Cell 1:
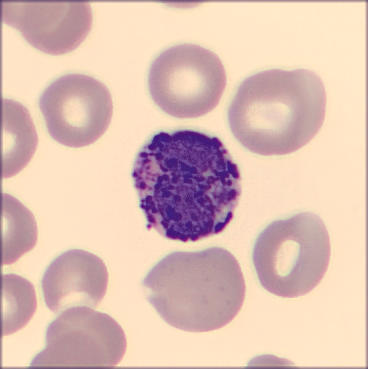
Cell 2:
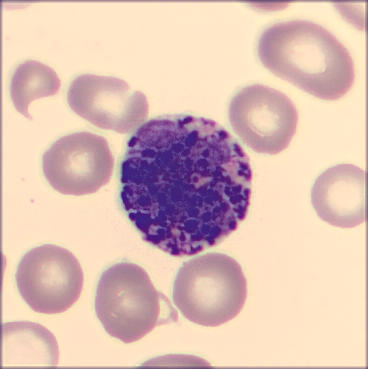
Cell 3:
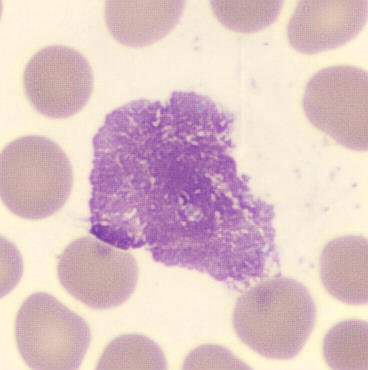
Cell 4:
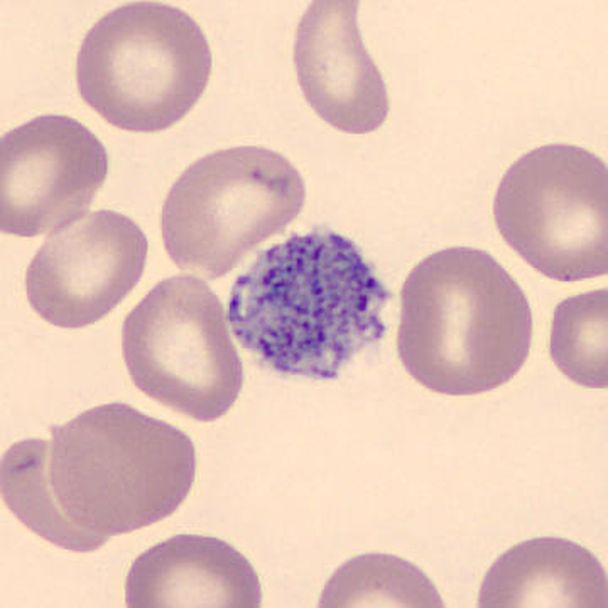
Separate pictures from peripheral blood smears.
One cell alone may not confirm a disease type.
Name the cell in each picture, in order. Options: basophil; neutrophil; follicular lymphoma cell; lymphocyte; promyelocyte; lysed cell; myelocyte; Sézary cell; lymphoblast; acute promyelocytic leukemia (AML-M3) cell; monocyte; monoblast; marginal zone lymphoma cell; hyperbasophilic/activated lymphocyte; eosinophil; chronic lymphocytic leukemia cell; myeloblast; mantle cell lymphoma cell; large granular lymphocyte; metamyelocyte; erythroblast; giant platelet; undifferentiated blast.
Cell 1: basophil
Cell 2: basophil
Cell 3: lysed cell
Cell 4: giant platelet